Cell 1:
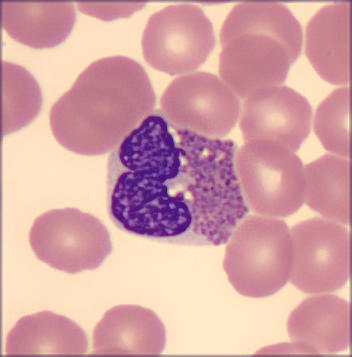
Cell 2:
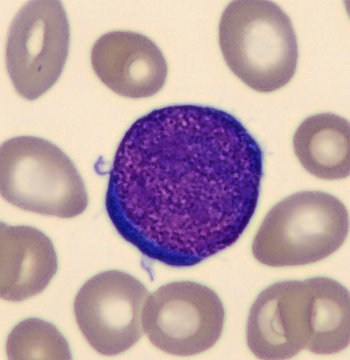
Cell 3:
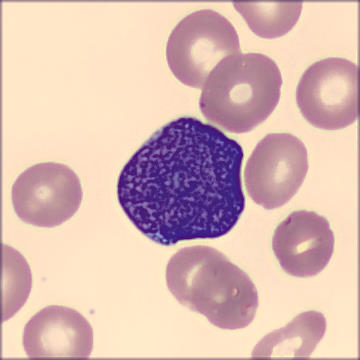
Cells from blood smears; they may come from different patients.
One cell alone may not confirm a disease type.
Cell 1: eosinophil
Cell 2: undifferentiated blast
Cell 3: undifferentiated blast